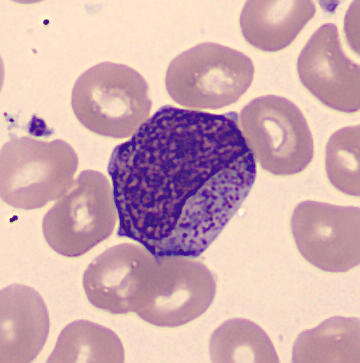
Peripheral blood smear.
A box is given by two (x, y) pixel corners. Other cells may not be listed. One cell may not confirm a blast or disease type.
Myelocyte: (106, 105)-(258, 259)